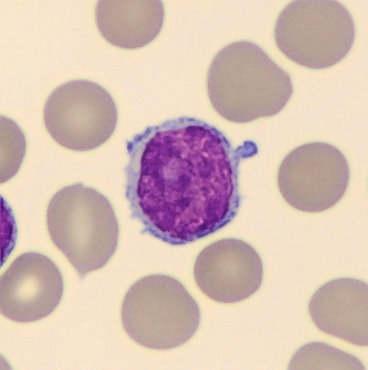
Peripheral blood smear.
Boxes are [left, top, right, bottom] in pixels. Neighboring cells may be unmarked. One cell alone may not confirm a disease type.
[0, 181, 20, 283]: chronic lymphocytic leukemia cell
[123, 112, 242, 248]: chronic lymphocytic leukemia cell